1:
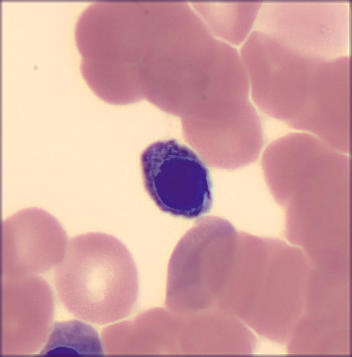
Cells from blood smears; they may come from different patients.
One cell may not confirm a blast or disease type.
Erythroblast.
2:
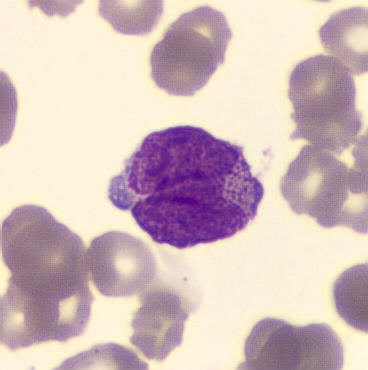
Acute promyelocytic leukemia (AML-M3) cell.
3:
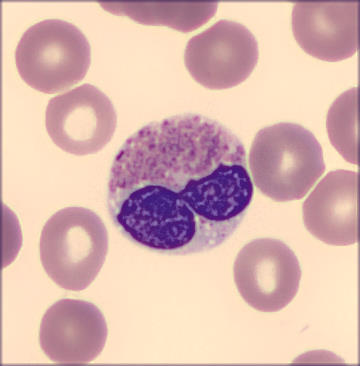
Eosinophil.